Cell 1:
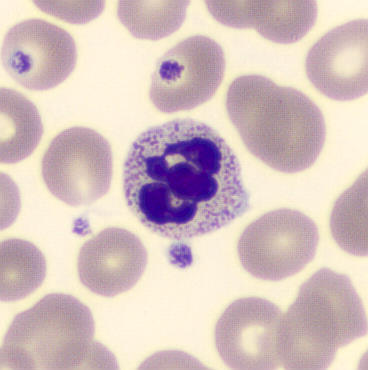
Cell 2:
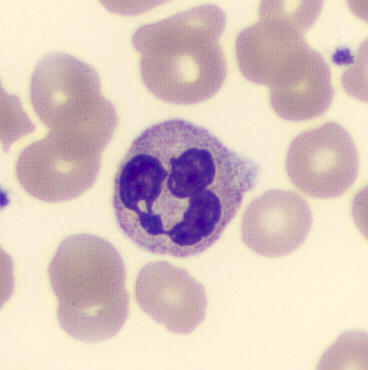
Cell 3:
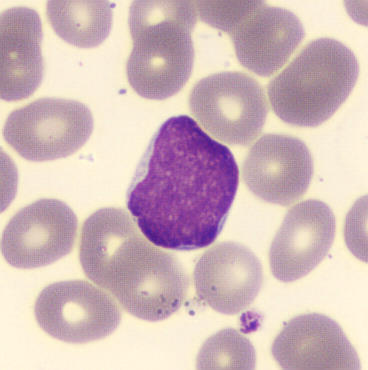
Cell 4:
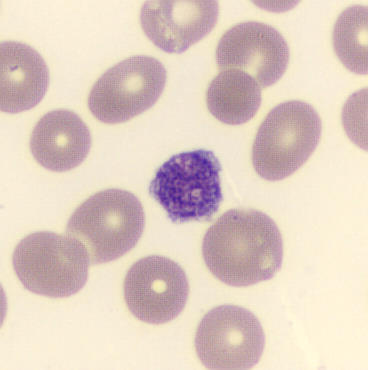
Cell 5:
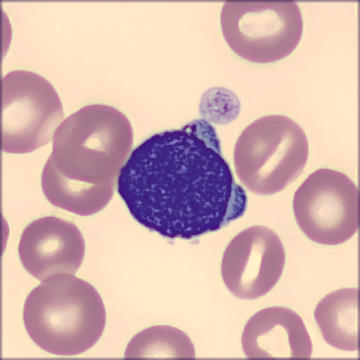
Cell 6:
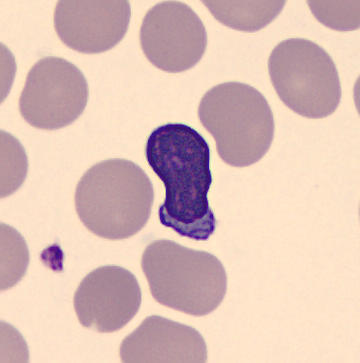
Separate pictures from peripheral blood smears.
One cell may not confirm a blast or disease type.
Cell 1: neutrophil
Cell 2: neutrophil
Cell 3: undifferentiated blast
Cell 4: giant platelet
Cell 5: myeloblast
Cell 6: hyperbasophilic/activated lymphocyte